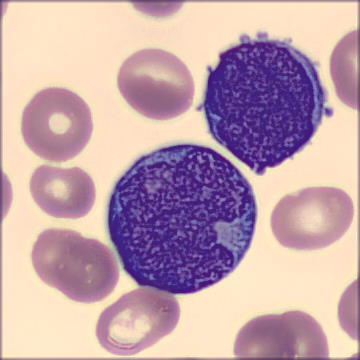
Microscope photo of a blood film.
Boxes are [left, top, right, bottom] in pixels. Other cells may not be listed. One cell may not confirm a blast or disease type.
Undifferentiated blast: [104, 141, 259, 295]
Undifferentiated blast: [201, 31, 326, 174]